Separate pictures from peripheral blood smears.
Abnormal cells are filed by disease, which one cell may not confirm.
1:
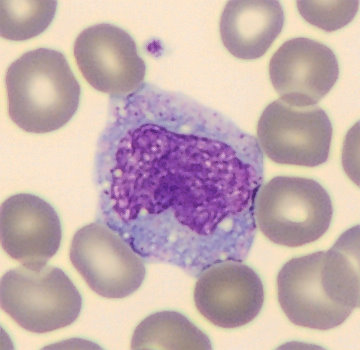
Monocyte.
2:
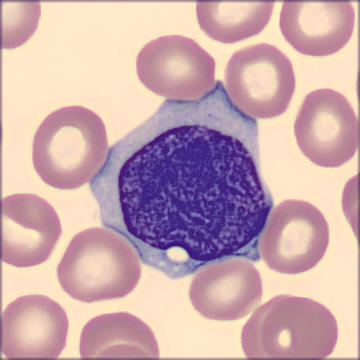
Hyperbasophilic/activated lymphocyte.
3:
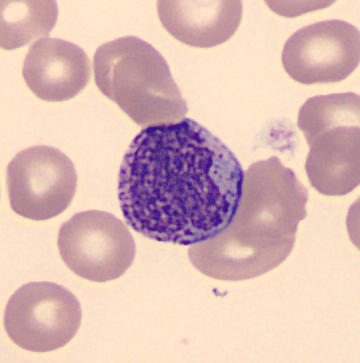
Myelocyte.